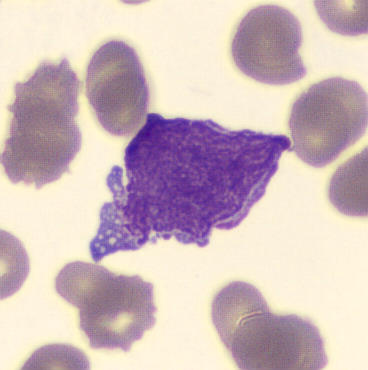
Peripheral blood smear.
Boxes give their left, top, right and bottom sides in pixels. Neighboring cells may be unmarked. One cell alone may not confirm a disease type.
Acute promyelocytic leukemia (AML-M3) cell: left=92, top=110, right=285, bottom=253